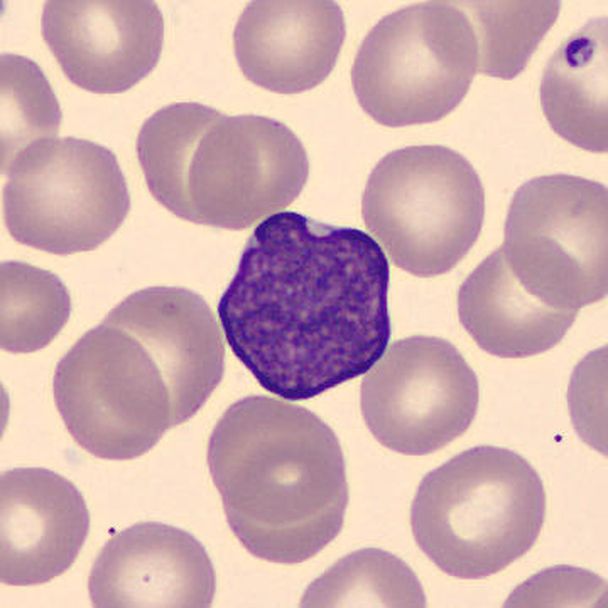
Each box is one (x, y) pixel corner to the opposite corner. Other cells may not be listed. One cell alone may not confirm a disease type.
Peripheral blood smear.
(217, 207) to (394, 400): follicular lymphoma cell